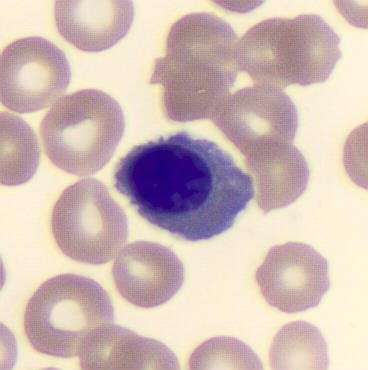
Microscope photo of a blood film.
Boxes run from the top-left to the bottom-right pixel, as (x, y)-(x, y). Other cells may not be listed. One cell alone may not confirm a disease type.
Erythroblast: (112, 129)-(256, 243)